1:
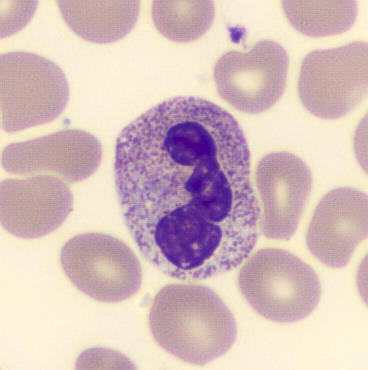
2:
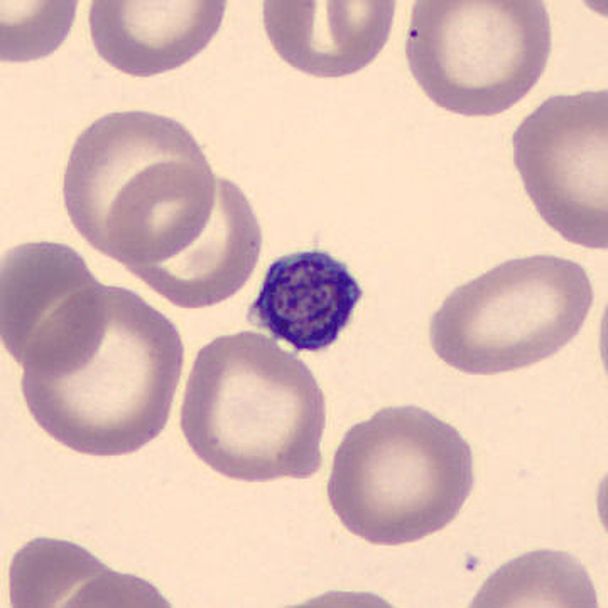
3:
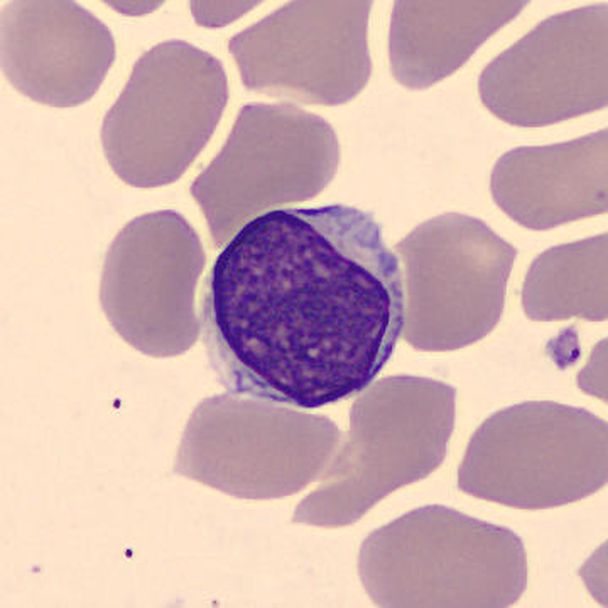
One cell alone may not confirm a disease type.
Cells from blood smears; they may come from different patients.
1: neutrophil
2: giant platelet
3: marginal zone lymphoma cell